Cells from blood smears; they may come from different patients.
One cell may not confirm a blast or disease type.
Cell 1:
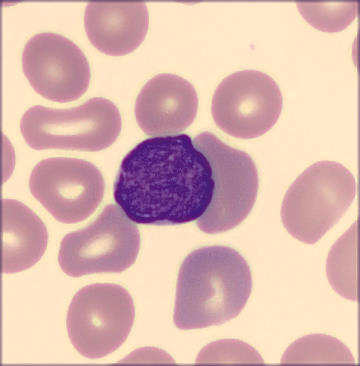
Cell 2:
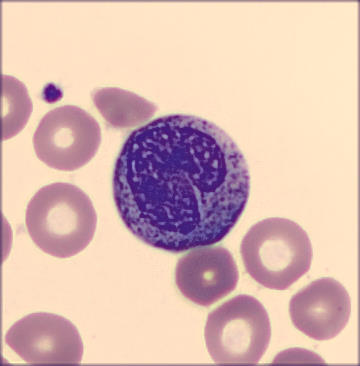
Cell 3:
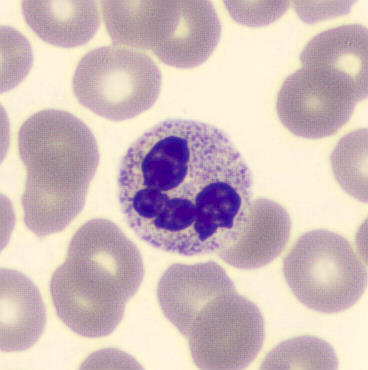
Cell 1: follicular lymphoma cell
Cell 2: metamyelocyte
Cell 3: neutrophil